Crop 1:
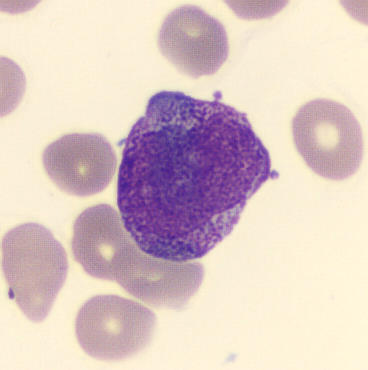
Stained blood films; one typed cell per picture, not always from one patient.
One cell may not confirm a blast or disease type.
Acute promyelocytic leukemia (AML-M3) cell.
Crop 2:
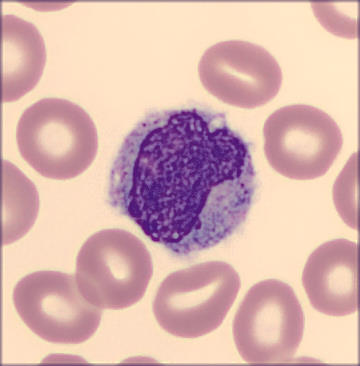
Monocyte.
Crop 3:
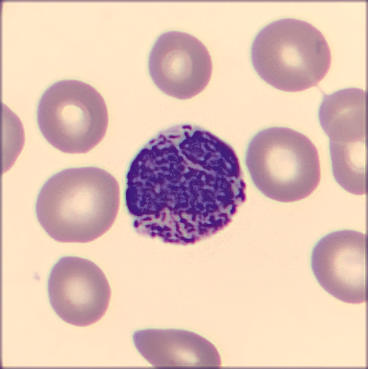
Basophil.
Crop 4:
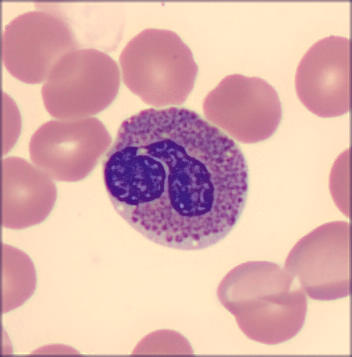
Eosinophil.